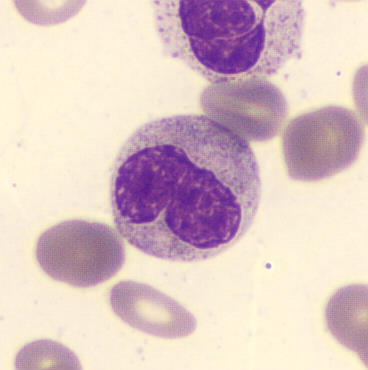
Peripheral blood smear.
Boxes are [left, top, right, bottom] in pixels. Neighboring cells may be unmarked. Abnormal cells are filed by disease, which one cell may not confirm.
Metamyelocyte: [106, 113, 263, 266]